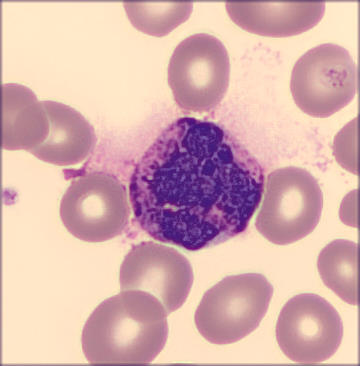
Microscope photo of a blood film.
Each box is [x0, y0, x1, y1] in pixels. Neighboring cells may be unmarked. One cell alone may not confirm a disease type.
Basophil: [127, 110, 264, 252]